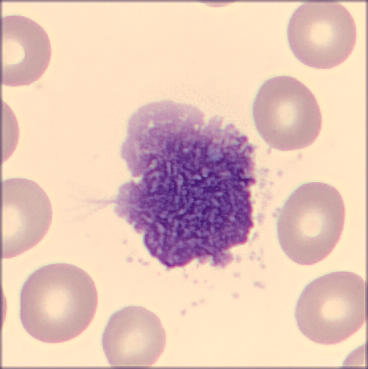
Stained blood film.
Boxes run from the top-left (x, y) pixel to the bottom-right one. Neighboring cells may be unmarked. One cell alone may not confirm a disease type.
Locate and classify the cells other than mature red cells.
Lysed cell: (115, 101) to (258, 270)